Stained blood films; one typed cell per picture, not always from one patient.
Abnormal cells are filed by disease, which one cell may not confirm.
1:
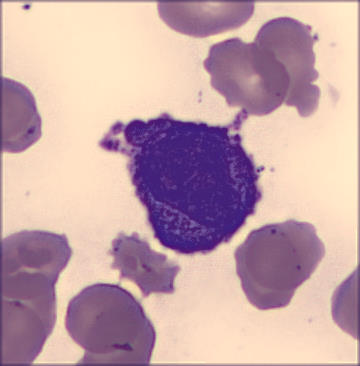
Acute promyelocytic leukemia (AML-M3) cell.
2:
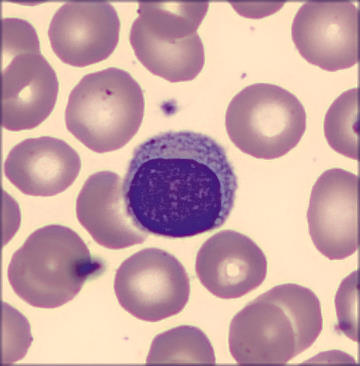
Large granular lymphocyte.
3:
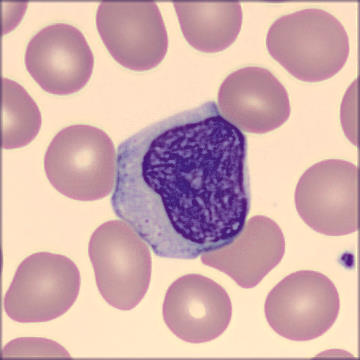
Large granular lymphocyte.
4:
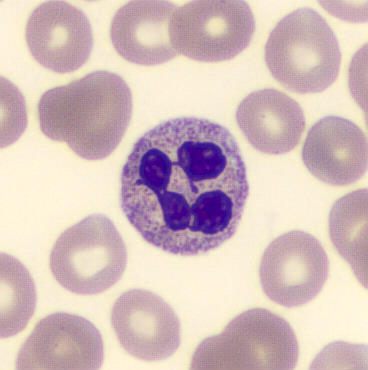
Neutrophil.